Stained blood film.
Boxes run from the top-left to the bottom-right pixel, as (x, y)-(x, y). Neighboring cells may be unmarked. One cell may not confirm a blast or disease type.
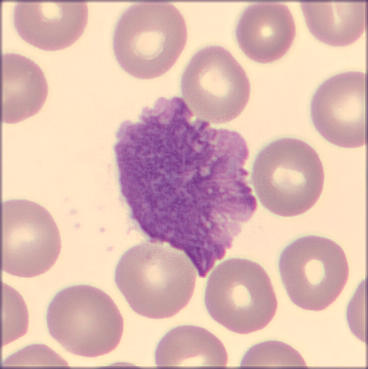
(111, 99)-(258, 277): lysed cell